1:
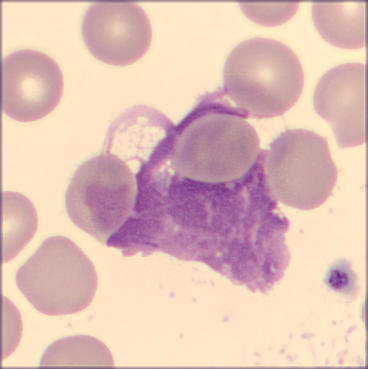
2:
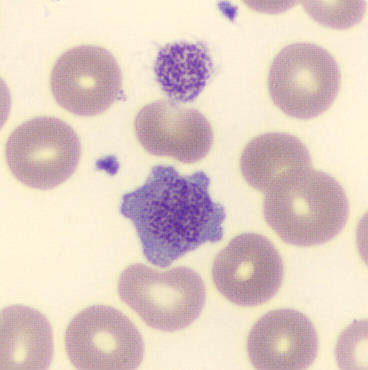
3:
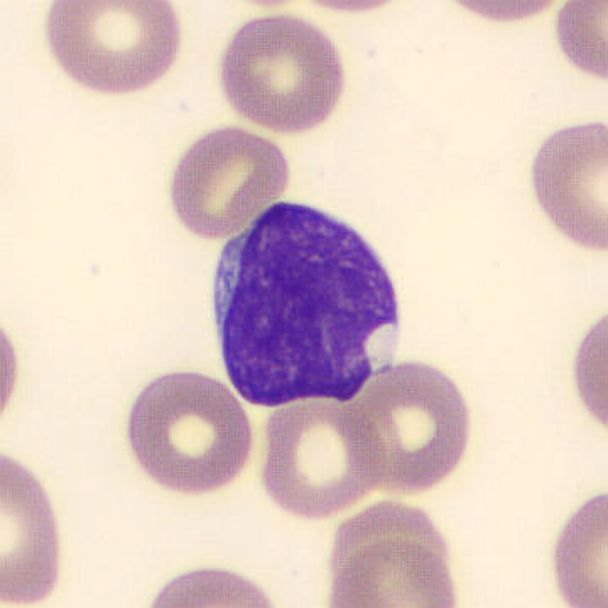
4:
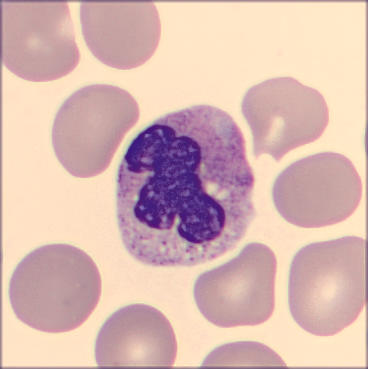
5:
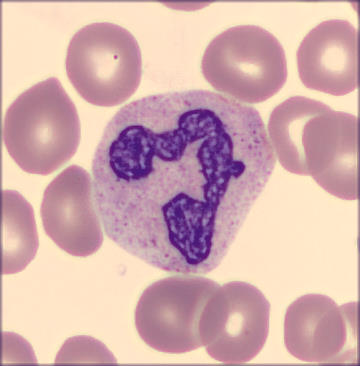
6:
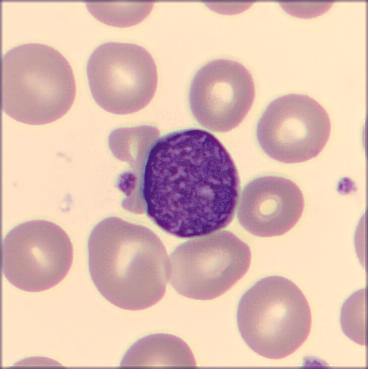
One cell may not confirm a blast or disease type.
Cells from blood smears; they may come from different patients.
1: lysed cell
2: giant platelet
3: undifferentiated blast
4: neutrophil
5: neutrophil
6: lymphoblast